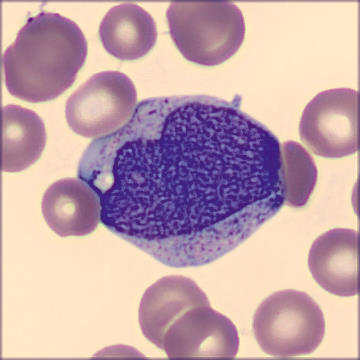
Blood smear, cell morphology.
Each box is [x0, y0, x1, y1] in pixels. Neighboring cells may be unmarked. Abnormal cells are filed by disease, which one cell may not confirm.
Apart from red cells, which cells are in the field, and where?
Acute promyelocytic leukemia (AML-M3) cell: [75, 92, 291, 270]